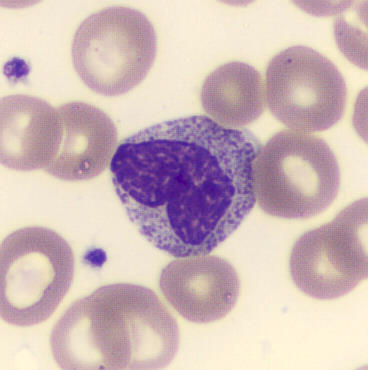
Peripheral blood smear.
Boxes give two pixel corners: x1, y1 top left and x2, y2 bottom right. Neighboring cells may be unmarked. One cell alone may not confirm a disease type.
Metamyelocyte: x1=109 y1=113 x2=262 y2=260